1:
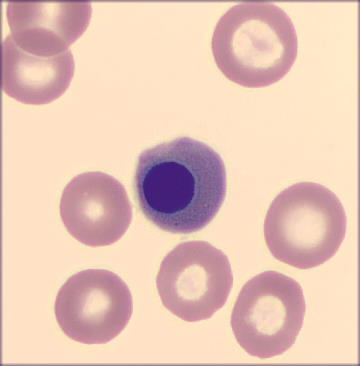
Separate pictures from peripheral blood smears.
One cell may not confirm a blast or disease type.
Erythroblast.
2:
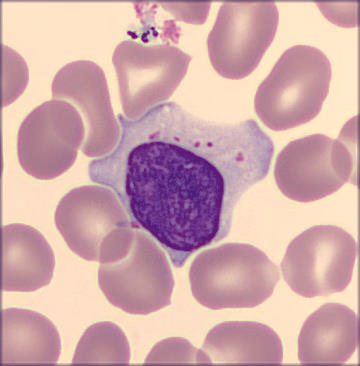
Large granular lymphocyte.
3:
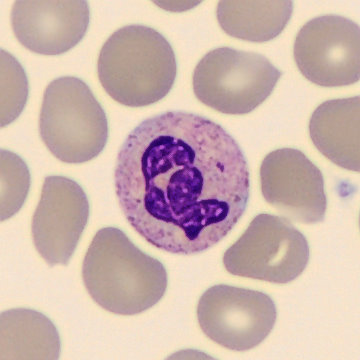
Neutrophil.
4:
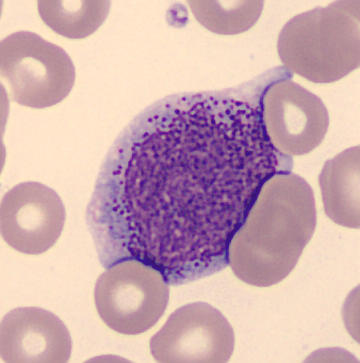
Promyelocyte.
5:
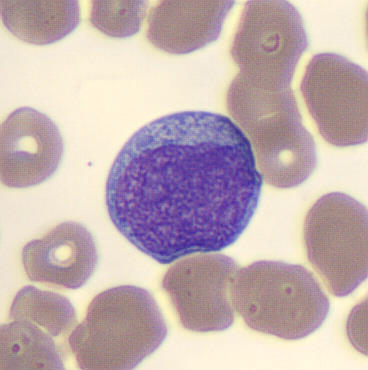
Myeloblast.
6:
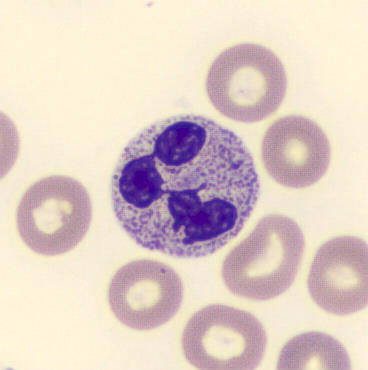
Neutrophil.